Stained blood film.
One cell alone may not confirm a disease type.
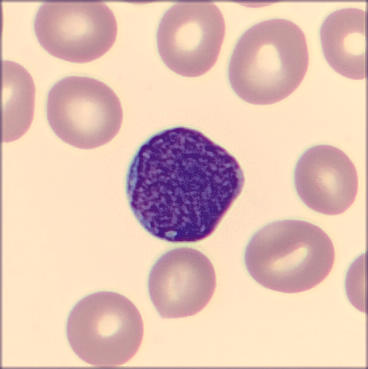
This is a lymphoblast.